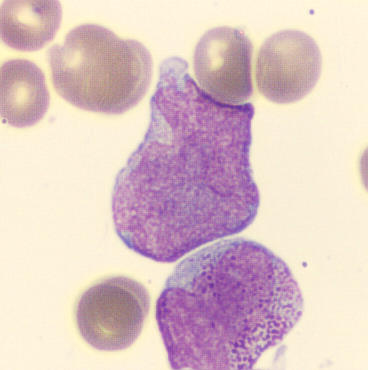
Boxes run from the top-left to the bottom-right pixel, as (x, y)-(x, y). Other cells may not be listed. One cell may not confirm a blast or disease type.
Stained blood film.
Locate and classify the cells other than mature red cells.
Acute promyelocytic leukemia (AML-M3) cell: (107, 54)-(263, 267)
Acute promyelocytic leukemia (AML-M3) cell: (146, 251)-(313, 370)